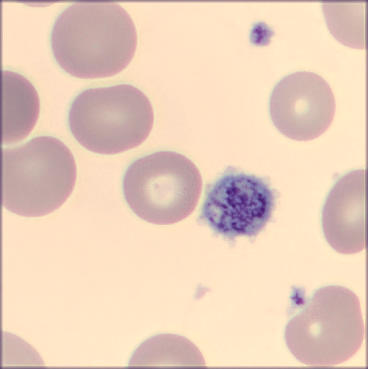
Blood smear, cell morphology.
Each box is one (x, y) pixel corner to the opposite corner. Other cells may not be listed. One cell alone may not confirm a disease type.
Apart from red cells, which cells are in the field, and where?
Giant platelet: (197, 170) to (277, 238)